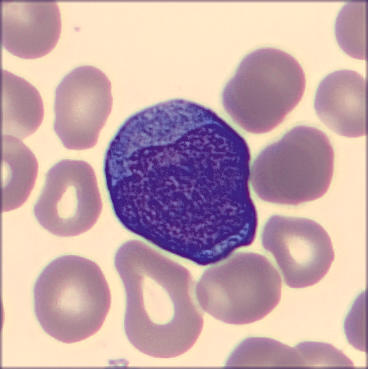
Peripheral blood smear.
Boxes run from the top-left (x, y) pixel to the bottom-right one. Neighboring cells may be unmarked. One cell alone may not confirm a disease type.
(100, 98) to (257, 267): myeloblast